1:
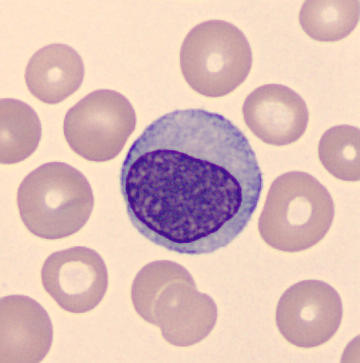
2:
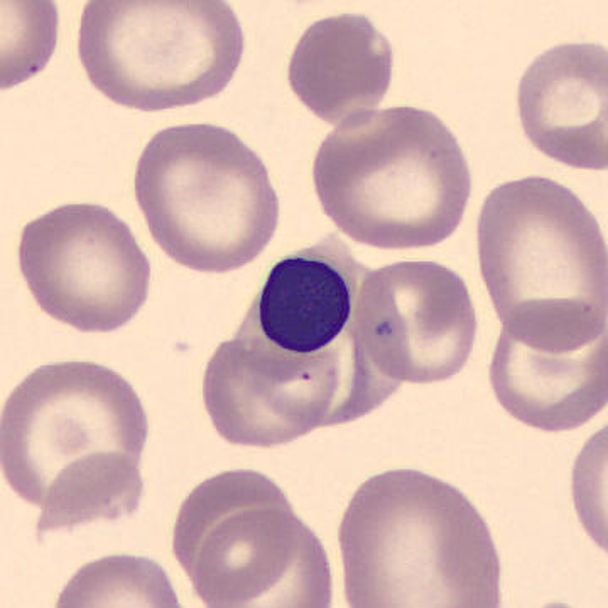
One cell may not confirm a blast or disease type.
Cells from blood smears; they may come from different patients.
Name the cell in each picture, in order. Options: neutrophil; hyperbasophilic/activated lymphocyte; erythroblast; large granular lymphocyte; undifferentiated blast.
1: hyperbasophilic/activated lymphocyte
2: erythroblast